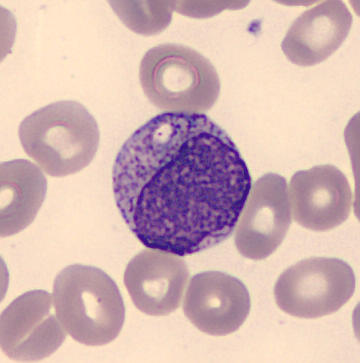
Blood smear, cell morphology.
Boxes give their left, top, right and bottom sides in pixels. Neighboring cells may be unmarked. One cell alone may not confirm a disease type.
Myelocyte: left=109, top=110, right=253, bottom=258